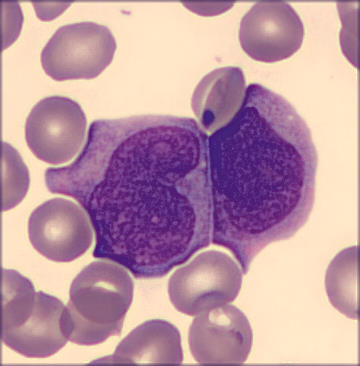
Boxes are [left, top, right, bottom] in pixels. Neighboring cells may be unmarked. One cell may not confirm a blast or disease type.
Microscope photo of a blood film.
Acute promyelocytic leukemia (AML-M3) cell: [49, 111, 215, 281]
Acute promyelocytic leukemia (AML-M3) cell: [205, 84, 317, 272]